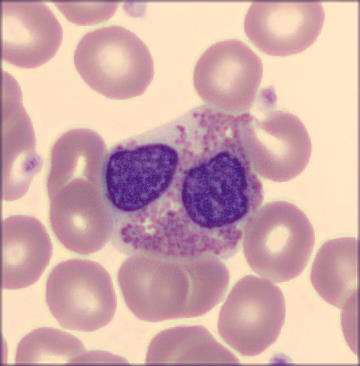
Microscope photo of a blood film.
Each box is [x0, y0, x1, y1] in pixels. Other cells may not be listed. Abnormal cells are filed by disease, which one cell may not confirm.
Eosinophil: [100, 106, 264, 260]